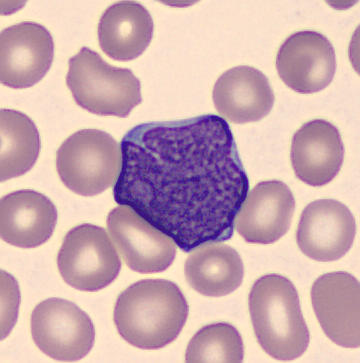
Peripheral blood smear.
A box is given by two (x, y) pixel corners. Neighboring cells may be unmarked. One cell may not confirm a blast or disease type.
Lymphoblast: (109, 113)-(250, 252)